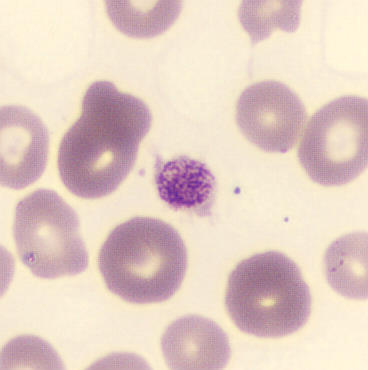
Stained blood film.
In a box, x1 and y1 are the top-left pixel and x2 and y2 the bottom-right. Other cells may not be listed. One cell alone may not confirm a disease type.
x1=138 y1=130 x2=247 y2=224: giant platelet